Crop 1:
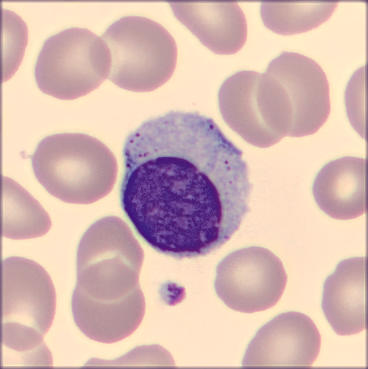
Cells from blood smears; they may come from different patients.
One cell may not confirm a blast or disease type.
Large granular lymphocyte.
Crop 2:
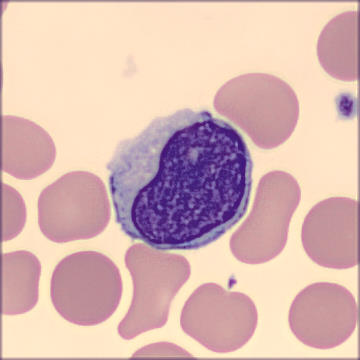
Chronic lymphocytic leukemia cell.